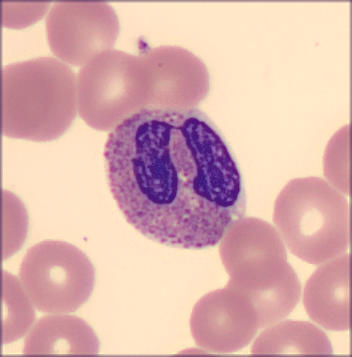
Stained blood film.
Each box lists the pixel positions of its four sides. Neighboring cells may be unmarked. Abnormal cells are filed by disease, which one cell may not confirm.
left=102, top=104, right=244, bottom=250: eosinophil